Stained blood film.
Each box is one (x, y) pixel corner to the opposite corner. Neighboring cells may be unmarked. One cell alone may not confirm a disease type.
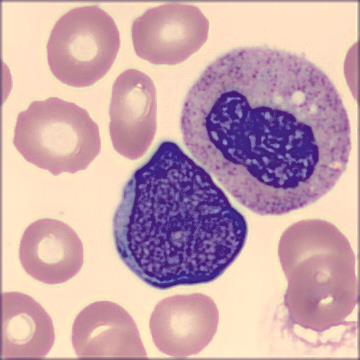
(111, 137) to (247, 291): undifferentiated blast